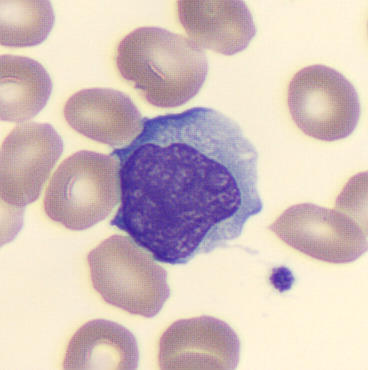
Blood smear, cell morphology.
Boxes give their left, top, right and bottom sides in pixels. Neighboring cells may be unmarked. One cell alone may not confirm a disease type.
Hyperbasophilic/activated lymphocyte: left=108, top=104, right=264, bottom=268